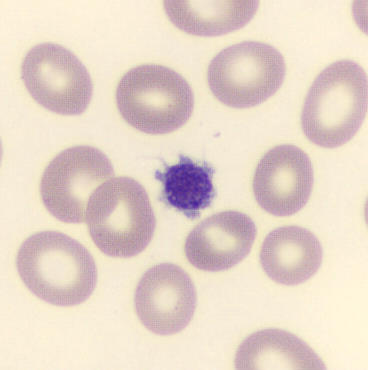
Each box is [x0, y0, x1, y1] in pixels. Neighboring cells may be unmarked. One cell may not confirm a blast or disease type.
Blood smear, cell morphology.
Giant platelet: [157, 156, 217, 218]